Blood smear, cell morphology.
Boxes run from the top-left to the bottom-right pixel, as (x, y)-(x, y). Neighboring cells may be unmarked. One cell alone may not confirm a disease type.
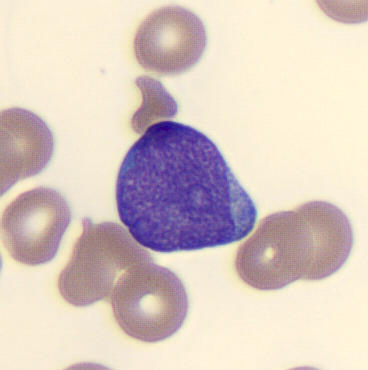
Myeloblast: (112, 119)-(259, 256)